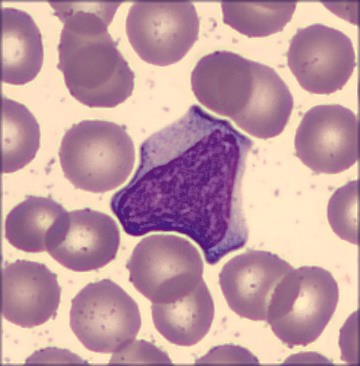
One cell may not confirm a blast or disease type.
Peripheral blood smear.
This is a hyperbasophilic/activated lymphocyte.